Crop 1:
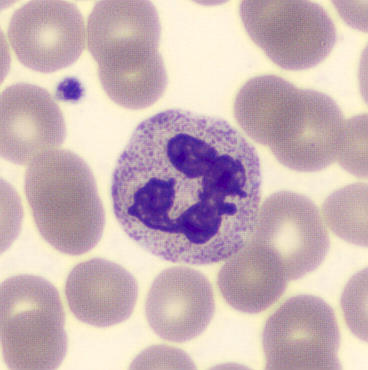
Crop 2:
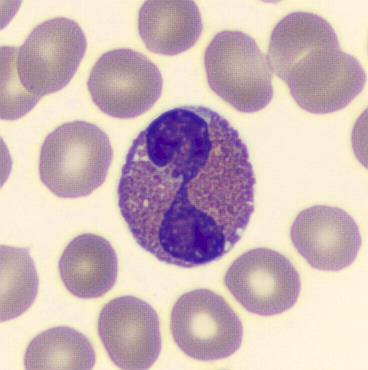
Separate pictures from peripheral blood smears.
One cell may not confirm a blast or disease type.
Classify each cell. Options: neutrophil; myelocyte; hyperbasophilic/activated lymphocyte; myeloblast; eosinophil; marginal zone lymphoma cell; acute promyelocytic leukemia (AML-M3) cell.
Crop 1: neutrophil
Crop 2: eosinophil